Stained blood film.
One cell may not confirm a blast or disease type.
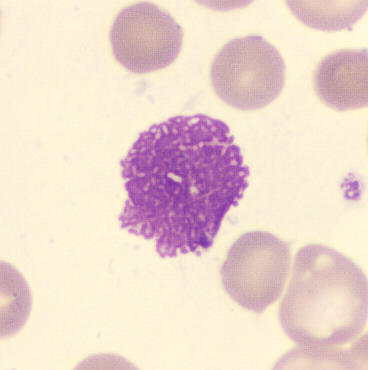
This is a lysed cell.